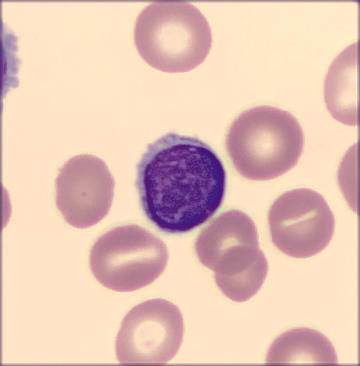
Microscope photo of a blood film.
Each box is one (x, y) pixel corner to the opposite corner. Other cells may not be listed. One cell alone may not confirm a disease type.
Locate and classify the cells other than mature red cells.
Chronic lymphocytic leukemia cell: (134, 131) to (226, 234)